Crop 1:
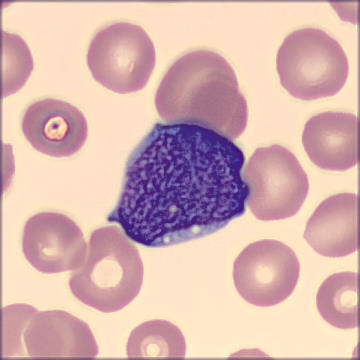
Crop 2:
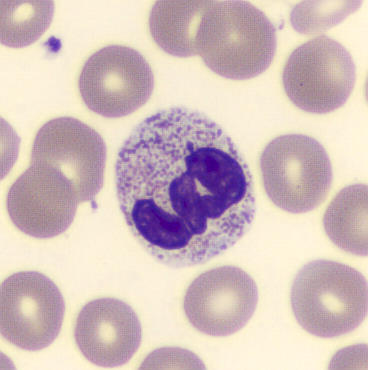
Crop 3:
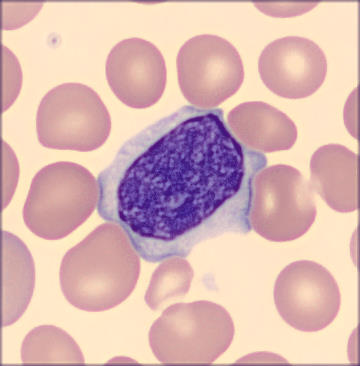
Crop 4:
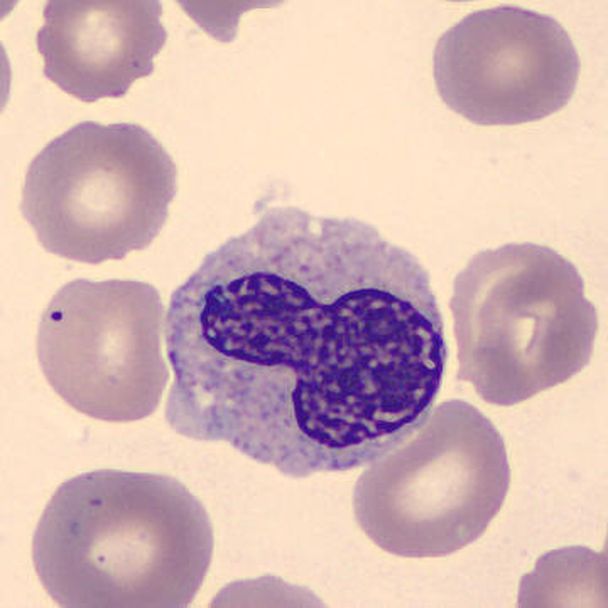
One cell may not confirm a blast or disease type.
Separate pictures from peripheral blood smears.
Crop 1: lymphoblast
Crop 2: neutrophil
Crop 3: chronic lymphocytic leukemia cell
Crop 4: monocyte